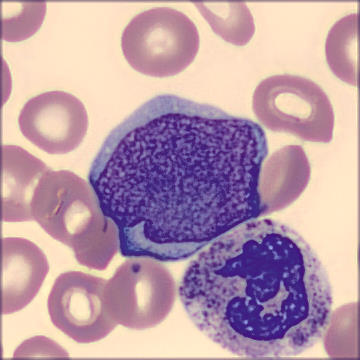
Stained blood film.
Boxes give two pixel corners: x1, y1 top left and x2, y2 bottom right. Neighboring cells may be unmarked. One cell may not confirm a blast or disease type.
Myeloblast: x1=89 y1=91 x2=269 y2=263